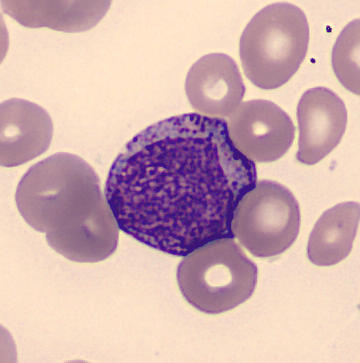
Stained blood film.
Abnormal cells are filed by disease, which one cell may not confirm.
The cell is a myelocyte.